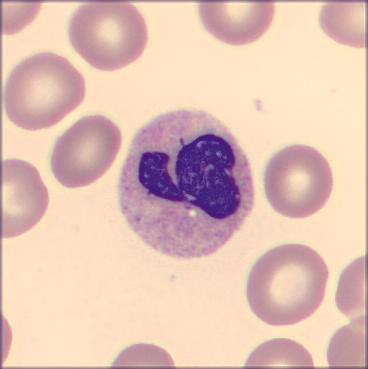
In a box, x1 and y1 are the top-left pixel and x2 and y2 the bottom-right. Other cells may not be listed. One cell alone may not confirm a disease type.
Peripheral blood smear.
x1=116 y1=106 x2=255 y2=260: neutrophil